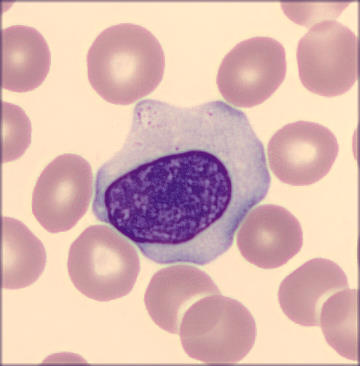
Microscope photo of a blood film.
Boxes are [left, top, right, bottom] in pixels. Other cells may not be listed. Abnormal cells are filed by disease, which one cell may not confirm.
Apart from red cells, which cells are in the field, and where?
Hyperbasophilic/activated lymphocyte: [89, 98, 269, 267]